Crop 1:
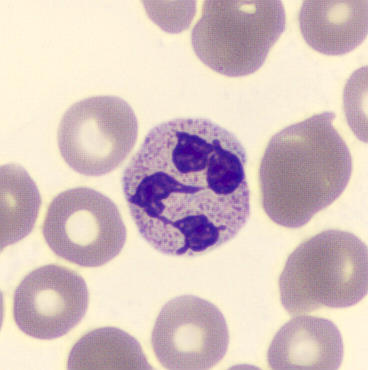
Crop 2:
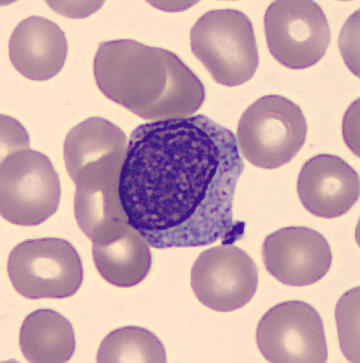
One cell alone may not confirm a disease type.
Stained blood films; one typed cell per picture, not always from one patient.
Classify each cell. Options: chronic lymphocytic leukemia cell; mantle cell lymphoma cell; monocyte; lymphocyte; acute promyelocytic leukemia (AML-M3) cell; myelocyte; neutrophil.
Crop 1: neutrophil
Crop 2: myelocyte